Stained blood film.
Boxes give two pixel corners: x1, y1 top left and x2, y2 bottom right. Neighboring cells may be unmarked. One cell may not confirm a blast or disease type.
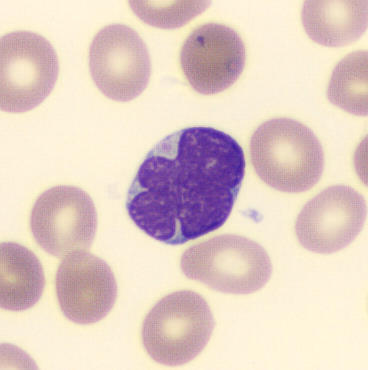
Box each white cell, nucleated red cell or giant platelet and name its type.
Mantle cell lymphoma cell: x1=124 y1=123 x2=247 y2=247